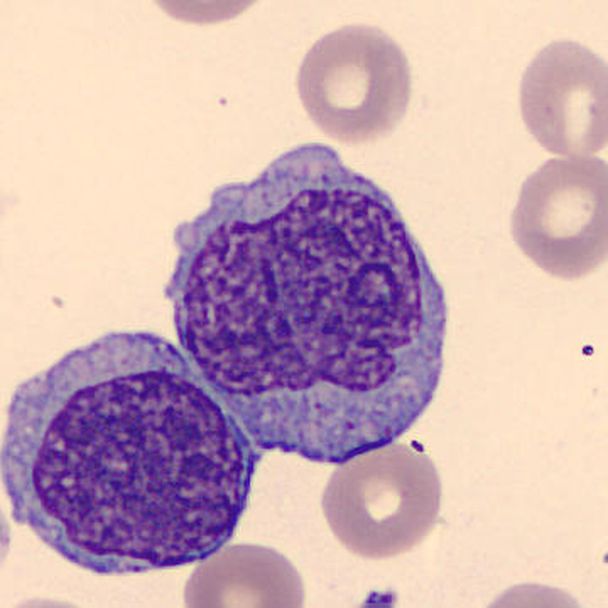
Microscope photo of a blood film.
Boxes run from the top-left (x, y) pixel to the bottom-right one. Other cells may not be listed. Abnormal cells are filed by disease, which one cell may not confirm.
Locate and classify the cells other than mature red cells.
Monoblast: (0, 328) to (265, 578)
Monoblast: (167, 143) to (448, 469)